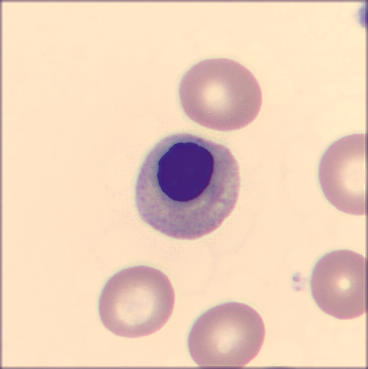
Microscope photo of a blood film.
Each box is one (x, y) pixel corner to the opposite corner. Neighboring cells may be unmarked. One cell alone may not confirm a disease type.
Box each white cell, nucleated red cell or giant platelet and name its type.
Erythroblast: (133, 132) to (240, 240)